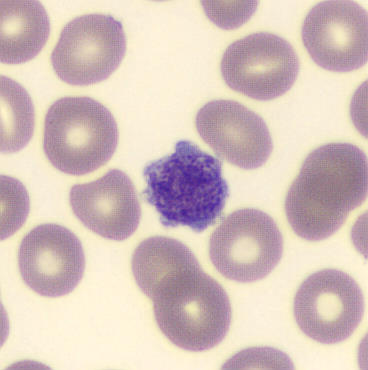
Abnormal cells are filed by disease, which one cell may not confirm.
Peripheral blood smear.
This is a giant platelet.